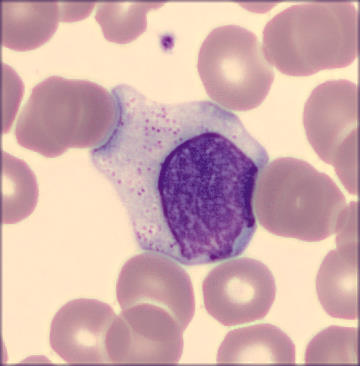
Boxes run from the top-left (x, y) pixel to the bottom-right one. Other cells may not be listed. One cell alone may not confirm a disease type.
Stained blood film.
Large granular lymphocyte: (90, 95) to (266, 268)